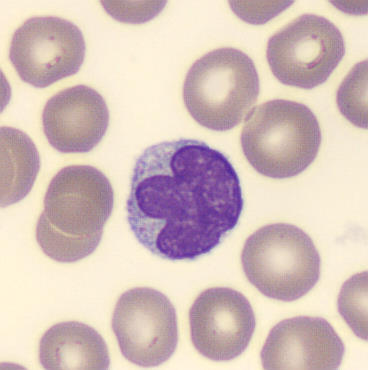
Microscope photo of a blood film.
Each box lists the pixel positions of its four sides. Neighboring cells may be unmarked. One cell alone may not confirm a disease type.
left=125, top=134, right=245, bottom=262: large granular lymphocyte